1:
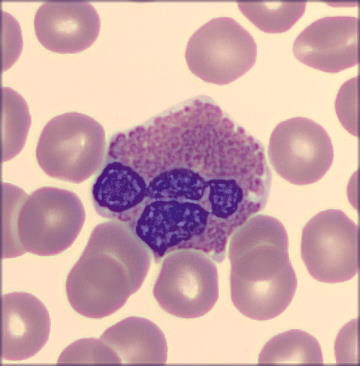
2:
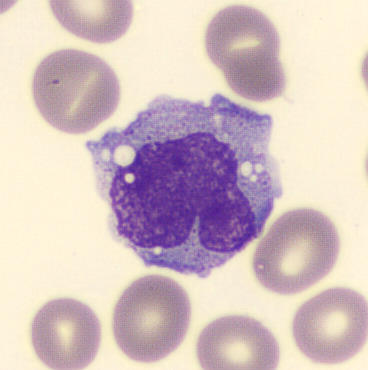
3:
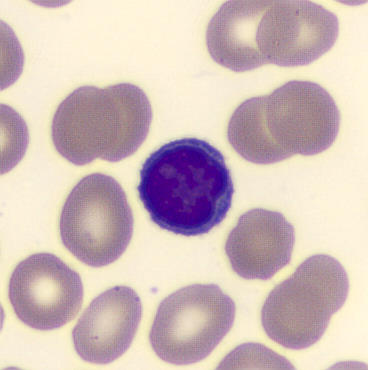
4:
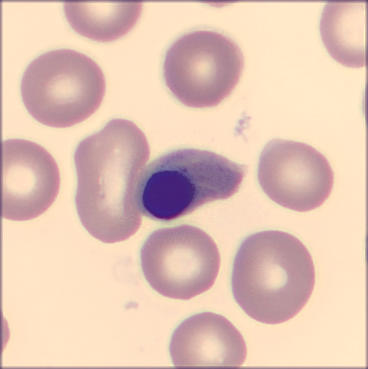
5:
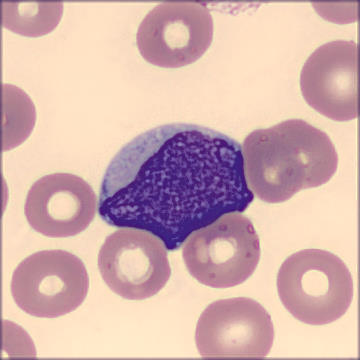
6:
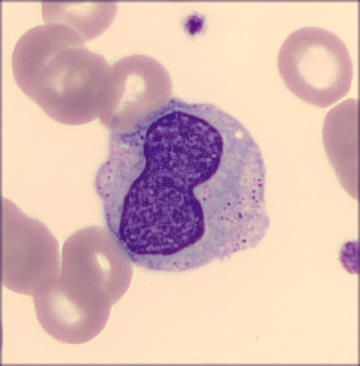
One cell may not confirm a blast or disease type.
Stained blood films; one typed cell per picture, not always from one patient.
1: eosinophil
2: monocyte
3: lymphocyte
4: erythroblast
5: undifferentiated blast
6: monocyte